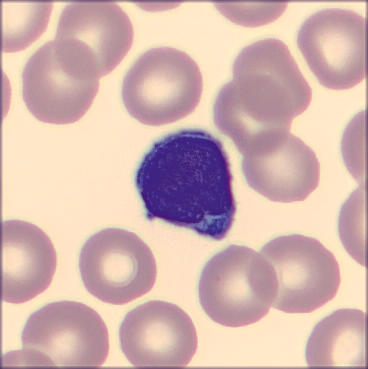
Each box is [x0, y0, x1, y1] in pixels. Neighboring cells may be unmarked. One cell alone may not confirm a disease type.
Stained blood film.
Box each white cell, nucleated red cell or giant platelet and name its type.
Lymphocyte: [133, 125, 235, 240]